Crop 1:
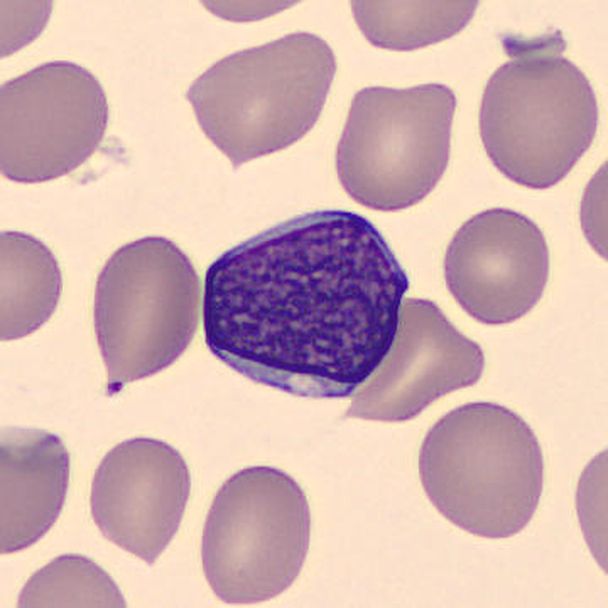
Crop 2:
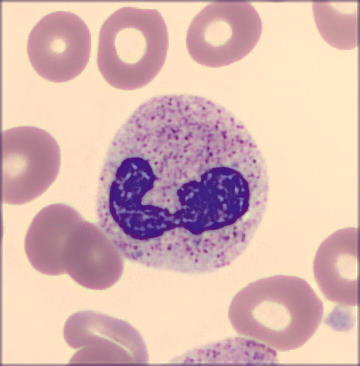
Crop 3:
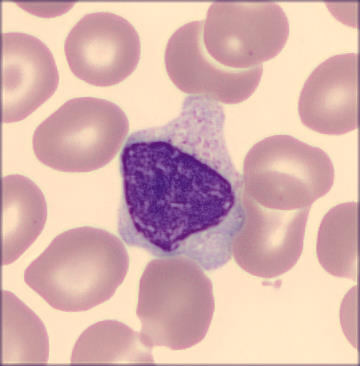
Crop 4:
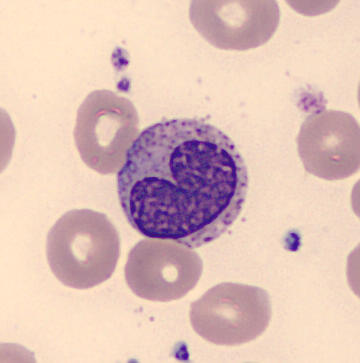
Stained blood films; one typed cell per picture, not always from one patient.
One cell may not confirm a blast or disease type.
Crop 1: undifferentiated blast
Crop 2: neutrophil
Crop 3: large granular lymphocyte
Crop 4: metamyelocyte